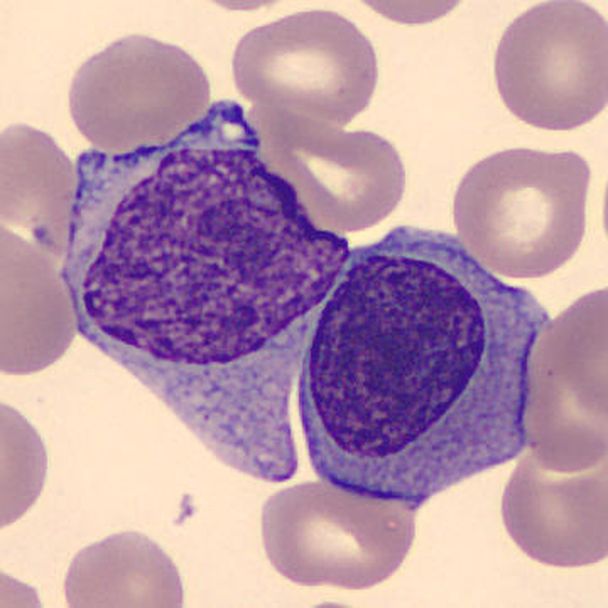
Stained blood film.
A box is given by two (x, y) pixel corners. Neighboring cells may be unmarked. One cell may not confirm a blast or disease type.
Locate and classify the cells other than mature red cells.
Monoblast: (64, 95)-(346, 485)
Monoblast: (293, 226)-(547, 510)